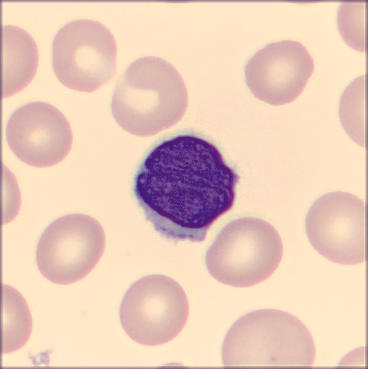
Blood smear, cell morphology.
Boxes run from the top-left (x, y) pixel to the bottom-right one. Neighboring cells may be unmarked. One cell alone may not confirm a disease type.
Lymphocyte: (131, 132) to (238, 242)